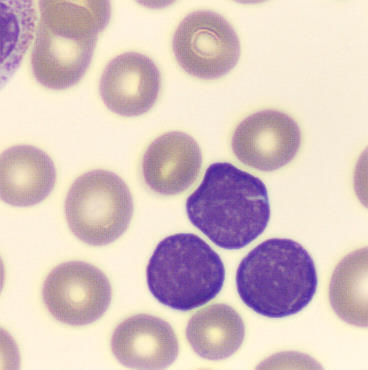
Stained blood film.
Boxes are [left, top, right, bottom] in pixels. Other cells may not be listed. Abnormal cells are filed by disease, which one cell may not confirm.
[144, 229, 224, 311]: follicular lymphoma cell
[185, 161, 272, 250]: follicular lymphoma cell
[233, 236, 320, 318]: follicular lymphoma cell
3 cells are marked: follicular lymphoma cell (3).